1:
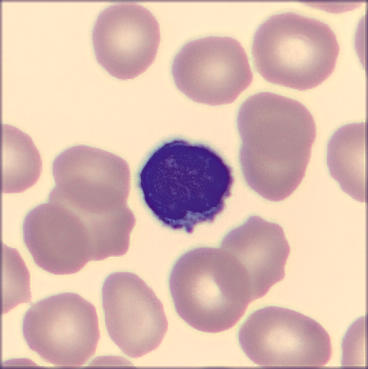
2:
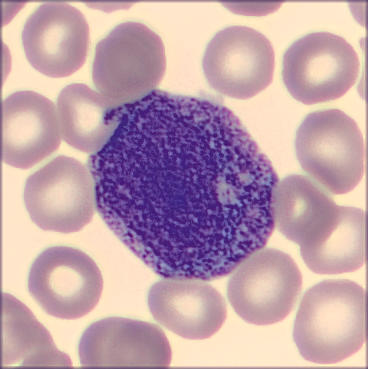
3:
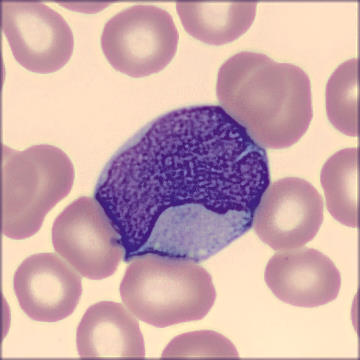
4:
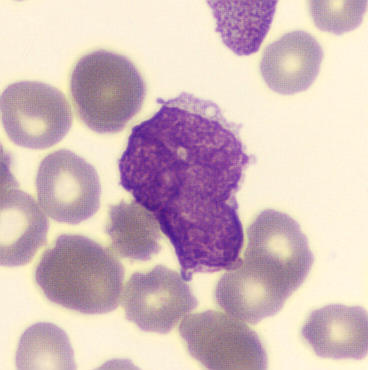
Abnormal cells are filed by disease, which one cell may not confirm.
Separate pictures from peripheral blood smears.
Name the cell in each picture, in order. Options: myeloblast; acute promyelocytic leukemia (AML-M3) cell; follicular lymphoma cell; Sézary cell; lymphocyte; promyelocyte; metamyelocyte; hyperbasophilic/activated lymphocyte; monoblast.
1: lymphocyte
2: promyelocyte
3: myeloblast
4: acute promyelocytic leukemia (AML-M3) cell